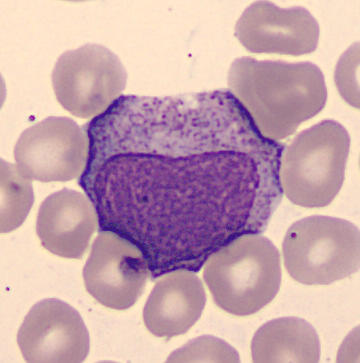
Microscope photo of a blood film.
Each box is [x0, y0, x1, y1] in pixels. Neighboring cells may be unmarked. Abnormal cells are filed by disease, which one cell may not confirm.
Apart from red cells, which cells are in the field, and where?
Promyelocyte: [79, 87, 282, 279]